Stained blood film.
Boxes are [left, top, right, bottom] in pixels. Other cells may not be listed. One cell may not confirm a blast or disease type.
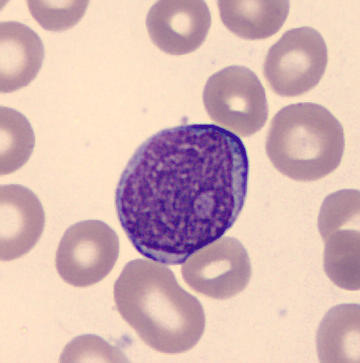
[113, 121, 251, 265]: lymphoblast